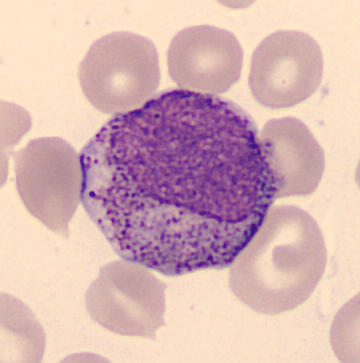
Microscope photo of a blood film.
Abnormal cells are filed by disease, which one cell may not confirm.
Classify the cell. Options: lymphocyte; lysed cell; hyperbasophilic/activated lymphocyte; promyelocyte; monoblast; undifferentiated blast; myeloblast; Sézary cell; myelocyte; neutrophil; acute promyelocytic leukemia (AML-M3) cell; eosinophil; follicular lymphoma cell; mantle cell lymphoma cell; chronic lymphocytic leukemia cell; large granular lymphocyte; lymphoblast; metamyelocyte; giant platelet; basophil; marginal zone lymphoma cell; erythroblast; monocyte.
This is a promyelocyte.